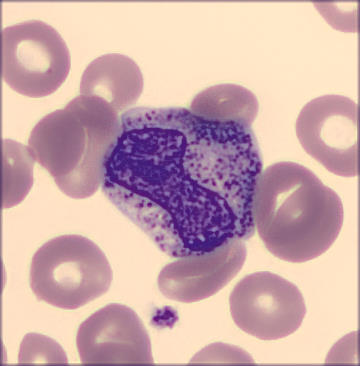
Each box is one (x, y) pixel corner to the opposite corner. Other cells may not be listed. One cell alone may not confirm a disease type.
Blood smear, cell morphology.
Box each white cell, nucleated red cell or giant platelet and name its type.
Metamyelocyte: (98, 99) to (264, 259)